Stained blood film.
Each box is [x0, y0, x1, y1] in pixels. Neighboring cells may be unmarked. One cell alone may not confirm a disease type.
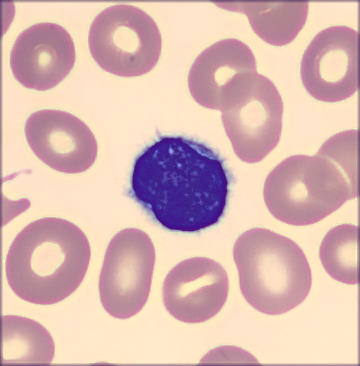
Lymphocyte: [127, 133, 231, 233]